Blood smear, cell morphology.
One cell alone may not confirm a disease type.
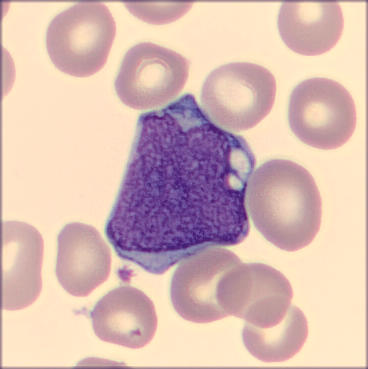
Myeloblast.